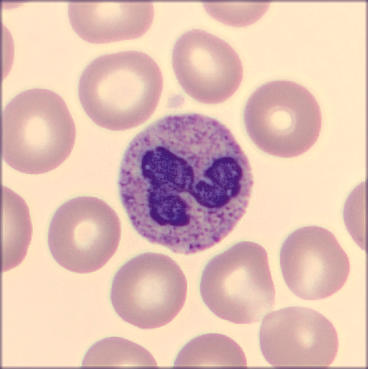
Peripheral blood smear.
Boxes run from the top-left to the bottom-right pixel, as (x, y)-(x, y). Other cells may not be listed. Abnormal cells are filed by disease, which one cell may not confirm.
Neutrophil: (116, 110)-(254, 256)